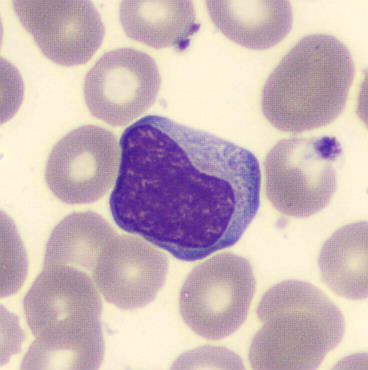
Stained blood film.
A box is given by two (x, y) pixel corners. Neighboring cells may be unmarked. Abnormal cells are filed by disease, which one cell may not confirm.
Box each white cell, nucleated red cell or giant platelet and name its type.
Hyperbasophilic/activated lymphocyte: (107, 114)-(263, 263)